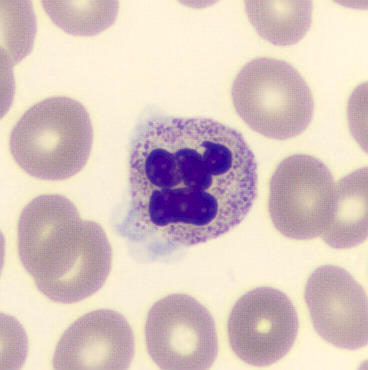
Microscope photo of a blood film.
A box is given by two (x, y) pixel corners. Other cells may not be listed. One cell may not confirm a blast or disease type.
Neutrophil: (114, 112)-(260, 263)